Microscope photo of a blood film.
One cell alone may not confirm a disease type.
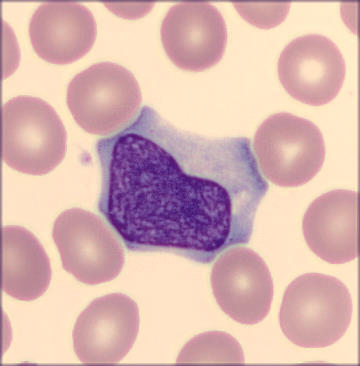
Classified as a hyperbasophilic/activated lymphocyte.